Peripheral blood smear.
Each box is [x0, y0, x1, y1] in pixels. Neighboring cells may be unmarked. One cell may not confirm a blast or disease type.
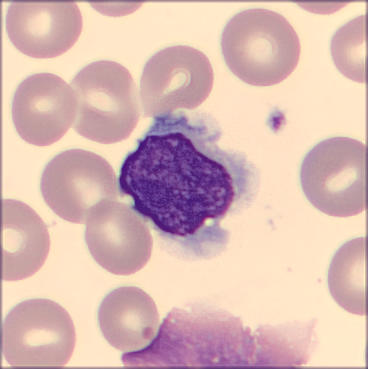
Lysed cell: [115, 285, 311, 369]
Chronic lymphocytic leukemia cell: [117, 108, 245, 259]